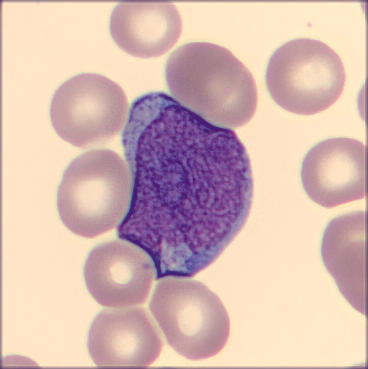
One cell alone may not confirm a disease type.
Microscope photo of a blood film.
This is a myeloblast.